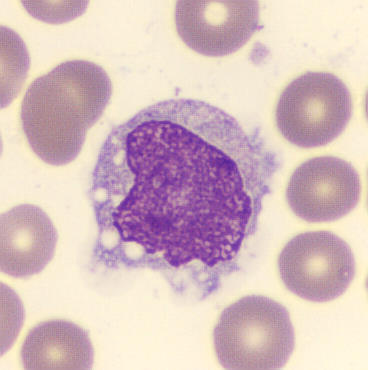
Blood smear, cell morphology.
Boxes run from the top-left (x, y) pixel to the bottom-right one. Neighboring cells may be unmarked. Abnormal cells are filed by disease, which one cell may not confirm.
(82, 95) to (276, 306): monocyte